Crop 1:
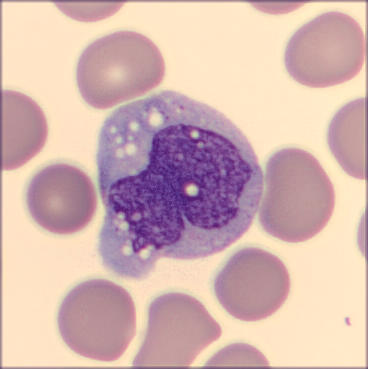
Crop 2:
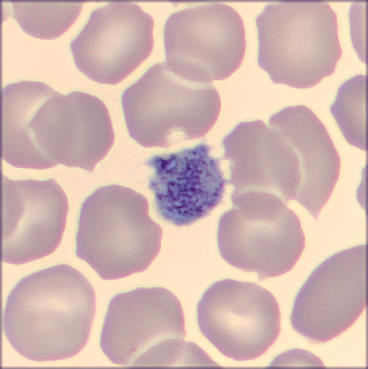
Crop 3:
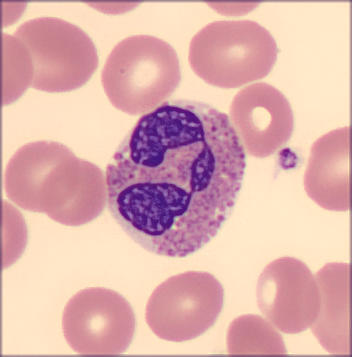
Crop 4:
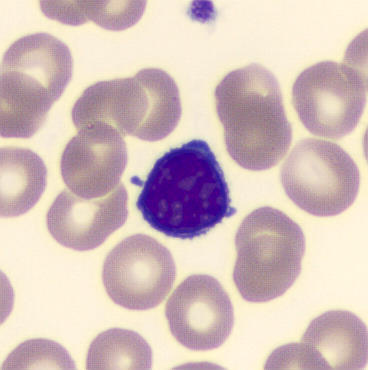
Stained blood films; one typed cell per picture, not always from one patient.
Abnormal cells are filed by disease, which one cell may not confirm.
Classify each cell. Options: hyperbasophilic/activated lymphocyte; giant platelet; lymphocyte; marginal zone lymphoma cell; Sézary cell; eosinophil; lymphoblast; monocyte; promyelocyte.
Crop 1: monocyte
Crop 2: giant platelet
Crop 3: eosinophil
Crop 4: marginal zone lymphoma cell